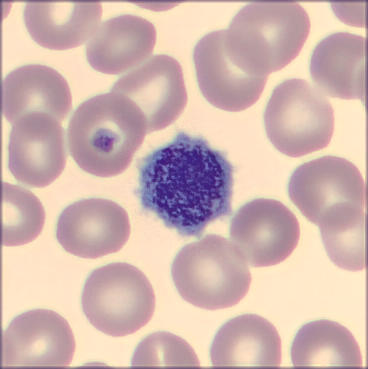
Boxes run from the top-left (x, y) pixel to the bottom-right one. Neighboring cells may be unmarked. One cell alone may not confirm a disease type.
Blood smear, cell morphology.
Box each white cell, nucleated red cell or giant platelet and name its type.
Giant platelet: (135, 131) to (234, 238)